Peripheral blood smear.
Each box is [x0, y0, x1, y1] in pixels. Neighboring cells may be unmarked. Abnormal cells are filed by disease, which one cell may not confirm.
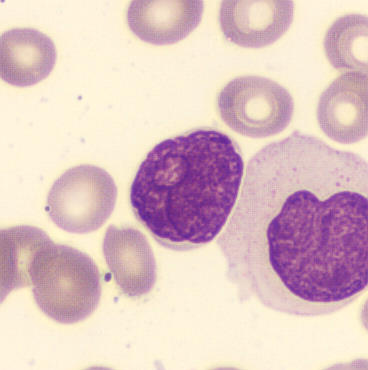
Lymphoblast: [128, 124, 245, 252]
Monocyte: [226, 145, 364, 316]